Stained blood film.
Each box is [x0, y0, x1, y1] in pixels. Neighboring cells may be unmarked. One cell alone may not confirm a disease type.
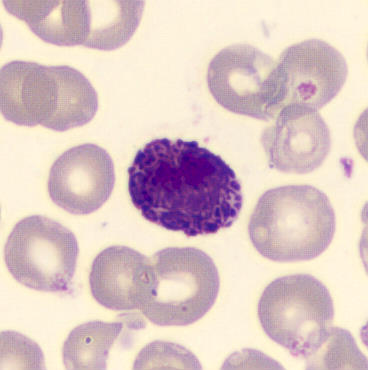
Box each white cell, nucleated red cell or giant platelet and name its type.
Basophil: [124, 134, 244, 240]